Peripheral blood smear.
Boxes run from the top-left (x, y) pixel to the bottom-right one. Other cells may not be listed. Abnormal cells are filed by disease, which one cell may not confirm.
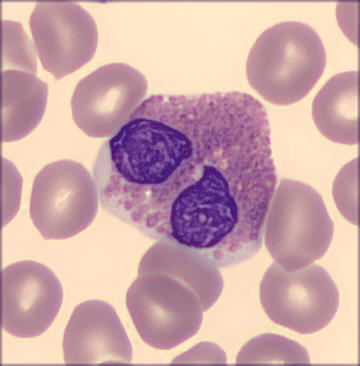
(92, 88) to (278, 269): eosinophil